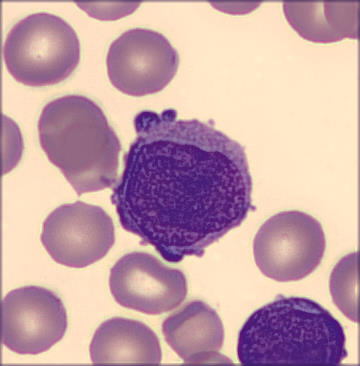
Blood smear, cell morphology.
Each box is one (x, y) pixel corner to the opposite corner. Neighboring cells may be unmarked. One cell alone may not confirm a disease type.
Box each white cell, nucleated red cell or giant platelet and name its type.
Acute promyelocytic leukemia (AML-M3) cell: (111, 110) to (254, 263)
Acute promyelocytic leukemia (AML-M3) cell: (236, 295) to (348, 365)